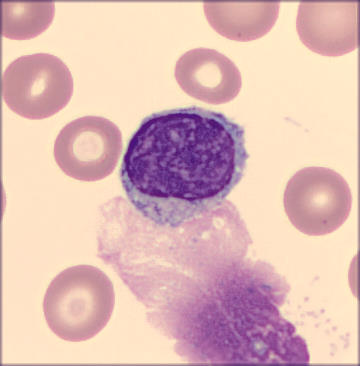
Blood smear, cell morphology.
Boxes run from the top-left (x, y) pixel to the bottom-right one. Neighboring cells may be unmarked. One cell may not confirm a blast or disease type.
Chronic lymphocytic leukemia cell: (120, 103) to (249, 228)
Lysed cell: (122, 260) to (295, 366)